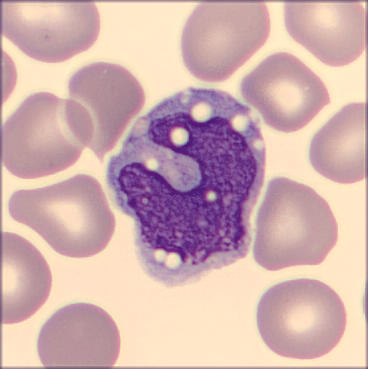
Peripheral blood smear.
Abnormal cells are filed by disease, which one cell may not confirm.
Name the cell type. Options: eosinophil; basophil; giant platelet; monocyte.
The cell is a monocyte.